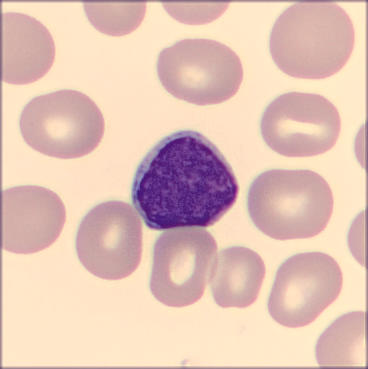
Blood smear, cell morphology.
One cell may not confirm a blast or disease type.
Cell type: chronic lymphocytic leukemia cell.